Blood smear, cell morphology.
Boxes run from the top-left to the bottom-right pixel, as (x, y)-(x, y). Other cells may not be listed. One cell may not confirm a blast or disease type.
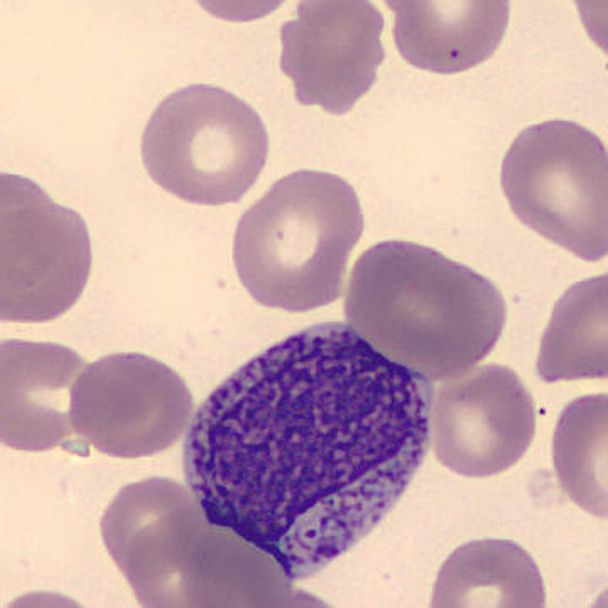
(182, 318)-(436, 577): myelocyte